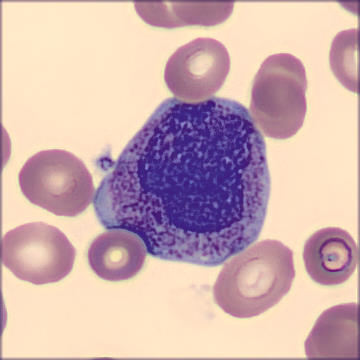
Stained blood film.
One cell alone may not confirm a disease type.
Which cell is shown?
Acute promyelocytic leukemia (AML-M3) cell.